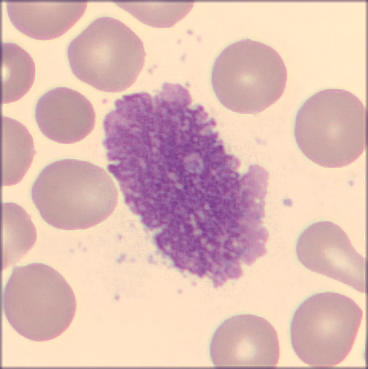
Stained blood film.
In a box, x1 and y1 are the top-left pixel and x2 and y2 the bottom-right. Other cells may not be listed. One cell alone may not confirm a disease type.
Lysed cell: x1=100 y1=80 x2=267 y2=286